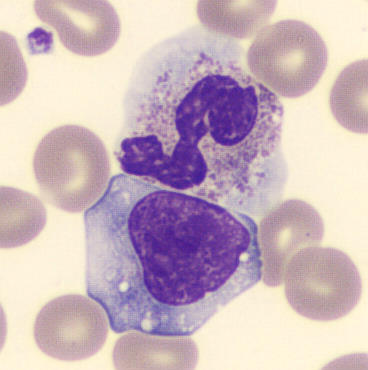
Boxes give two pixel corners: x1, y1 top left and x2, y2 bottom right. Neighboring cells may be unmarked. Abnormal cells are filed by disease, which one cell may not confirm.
Peripheral blood smear.
x1=83 y1=181 x2=280 y2=370: hyperbasophilic/activated lymphocyte
x1=96 y1=36 x2=285 y2=176: neutrophil